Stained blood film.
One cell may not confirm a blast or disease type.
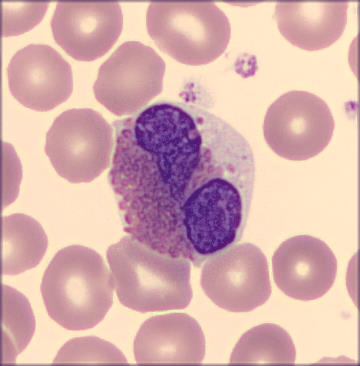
The cell is an eosinophil.